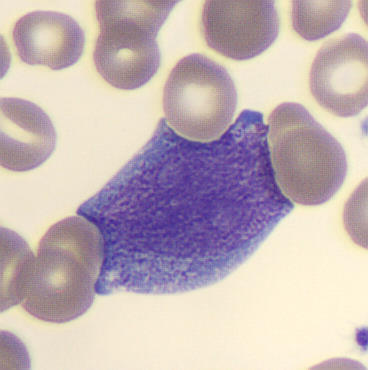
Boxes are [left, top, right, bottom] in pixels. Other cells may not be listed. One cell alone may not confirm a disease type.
Stained blood film.
Myeloblast: [78, 105, 293, 298]